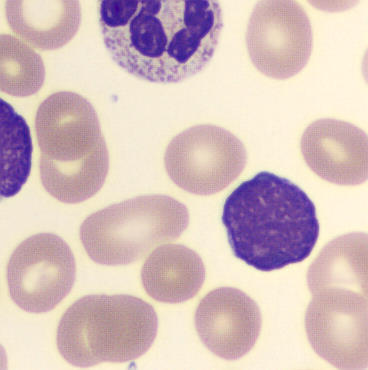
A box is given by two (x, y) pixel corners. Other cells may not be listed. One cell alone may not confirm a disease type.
Stained blood film.
Neutrophil: (97, 0)-(230, 70)
Mantle cell lymphoma cell: (221, 170)-(319, 271)